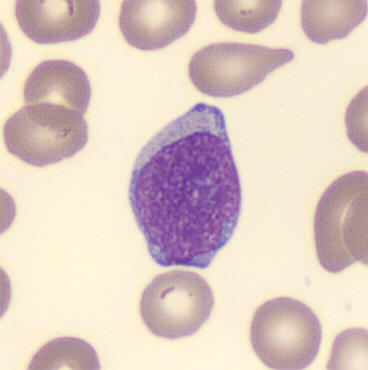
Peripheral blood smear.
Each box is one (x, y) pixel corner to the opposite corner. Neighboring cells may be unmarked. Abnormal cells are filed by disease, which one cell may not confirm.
Undifferentiated blast: (125, 101) to (247, 272)